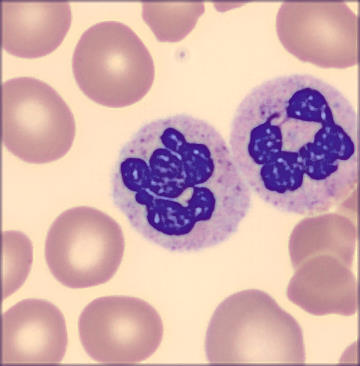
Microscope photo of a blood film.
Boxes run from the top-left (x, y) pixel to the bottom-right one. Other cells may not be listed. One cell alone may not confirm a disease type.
Neutrophil: (108, 113) to (249, 257)
Neutrophil: (228, 70) to (357, 215)